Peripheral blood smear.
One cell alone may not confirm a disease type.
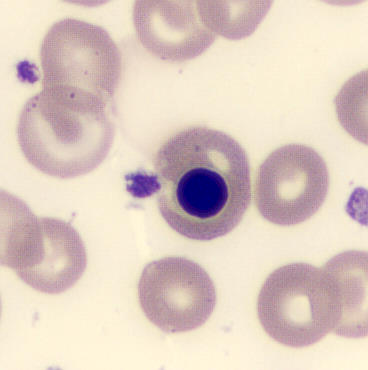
Cell type: erythroblast.